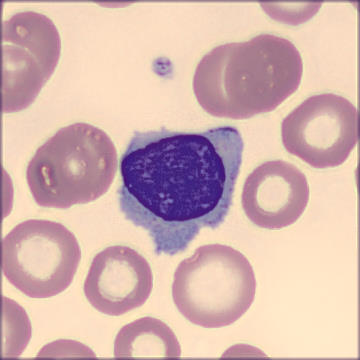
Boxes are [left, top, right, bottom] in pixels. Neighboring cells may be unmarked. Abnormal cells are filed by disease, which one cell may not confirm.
Stained blood film.
Large granular lymphocyte: [117, 125, 243, 255]